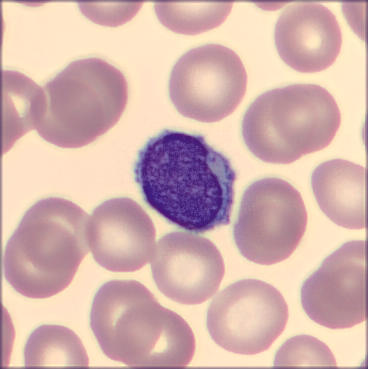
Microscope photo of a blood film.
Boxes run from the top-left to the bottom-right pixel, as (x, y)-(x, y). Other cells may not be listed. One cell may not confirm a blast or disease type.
Lymphocyte: (133, 127)-(237, 232)